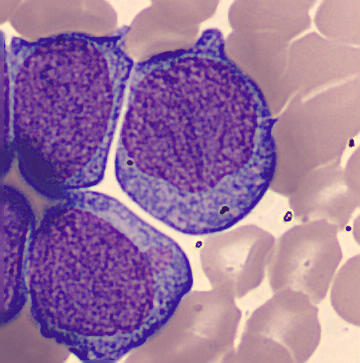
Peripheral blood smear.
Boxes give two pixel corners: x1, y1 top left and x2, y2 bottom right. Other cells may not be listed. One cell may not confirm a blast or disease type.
Monoblast: x1=7 y1=20 x2=130 y2=200
Monoblast: x1=25 y1=191 x2=190 y2=361
Monoblast: x1=112 y1=27 x2=277 y2=238
3 cells are marked: monoblast (3).